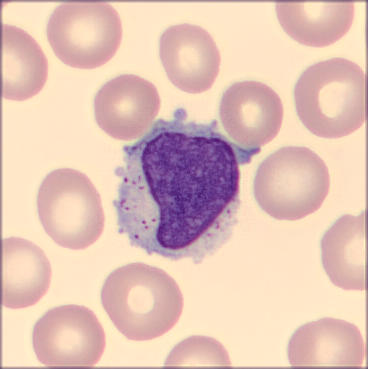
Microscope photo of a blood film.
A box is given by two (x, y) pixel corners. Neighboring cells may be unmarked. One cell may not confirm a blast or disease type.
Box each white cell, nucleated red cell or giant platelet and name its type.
Large granular lymphocyte: (112, 108)-(241, 263)